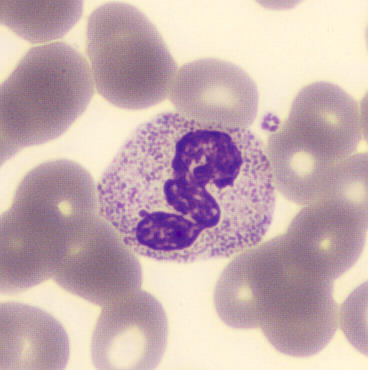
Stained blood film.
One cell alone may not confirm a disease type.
Classified as a neutrophil.